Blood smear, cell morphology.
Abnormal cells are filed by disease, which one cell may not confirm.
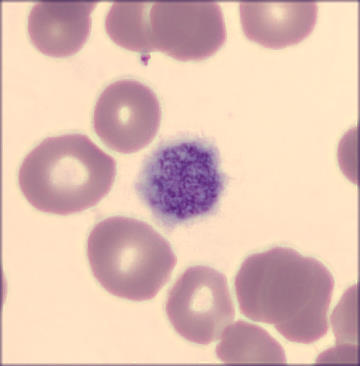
Giant platelet.